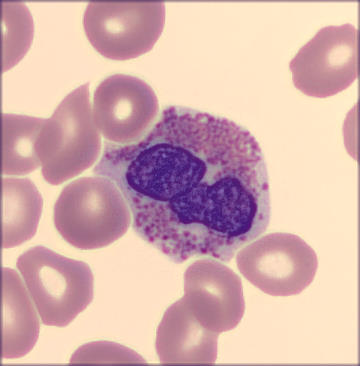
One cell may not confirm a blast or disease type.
Stained blood film.
This is an eosinophil.